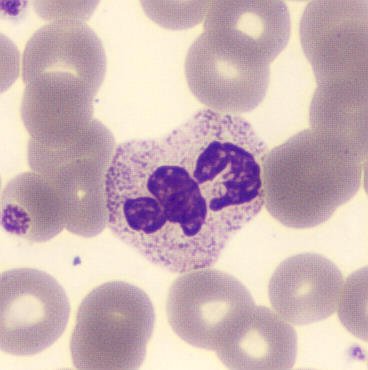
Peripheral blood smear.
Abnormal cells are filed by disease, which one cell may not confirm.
The cell is a neutrophil.